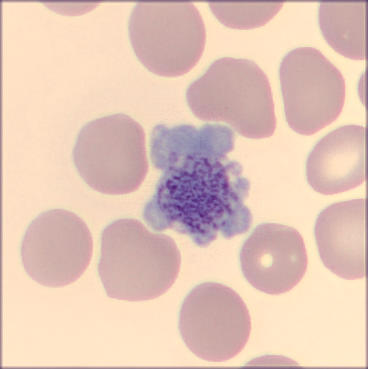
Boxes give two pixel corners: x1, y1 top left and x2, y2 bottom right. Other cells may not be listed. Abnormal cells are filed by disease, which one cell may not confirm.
Stained blood film.
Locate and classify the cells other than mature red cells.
Giant platelet: x1=142 y1=122 x2=251 y2=246